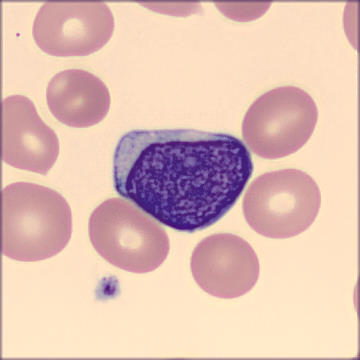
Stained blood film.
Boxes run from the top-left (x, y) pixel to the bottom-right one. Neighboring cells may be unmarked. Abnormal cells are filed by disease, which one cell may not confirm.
Undifferentiated blast: (111, 124) to (255, 233)